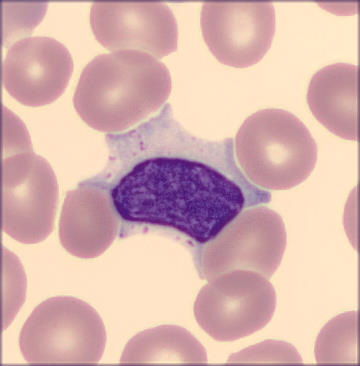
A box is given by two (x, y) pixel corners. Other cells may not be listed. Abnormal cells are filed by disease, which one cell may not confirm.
Blood smear, cell morphology.
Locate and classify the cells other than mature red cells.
Large granular lymphocyte: (99, 107)-(251, 253)